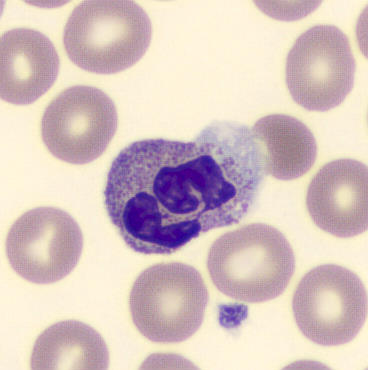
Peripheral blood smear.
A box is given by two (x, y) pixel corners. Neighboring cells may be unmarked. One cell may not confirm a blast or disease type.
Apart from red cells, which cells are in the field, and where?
Neutrophil: (101, 121)-(263, 259)